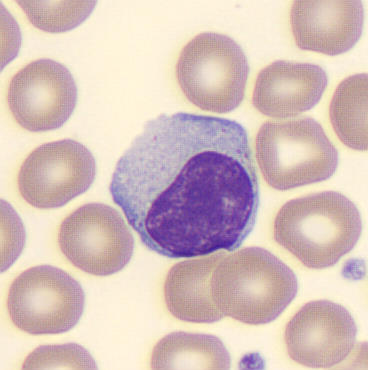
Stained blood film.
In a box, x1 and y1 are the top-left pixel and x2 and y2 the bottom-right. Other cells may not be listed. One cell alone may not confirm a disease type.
Large granular lymphocyte: x1=108 y1=106 x2=263 y2=260